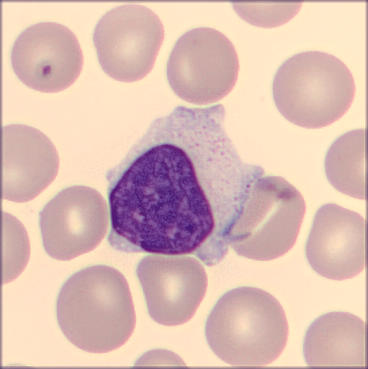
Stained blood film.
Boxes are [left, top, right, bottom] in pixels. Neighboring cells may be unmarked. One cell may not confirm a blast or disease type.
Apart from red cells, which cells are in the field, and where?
Large granular lymphocyte: [103, 105, 250, 267]